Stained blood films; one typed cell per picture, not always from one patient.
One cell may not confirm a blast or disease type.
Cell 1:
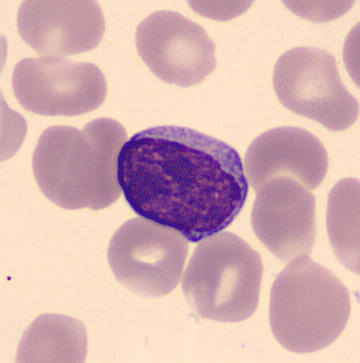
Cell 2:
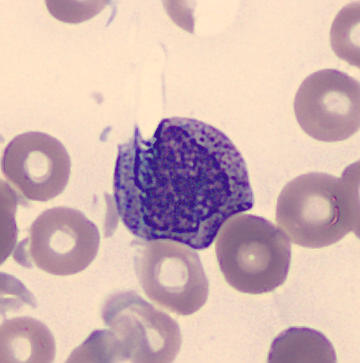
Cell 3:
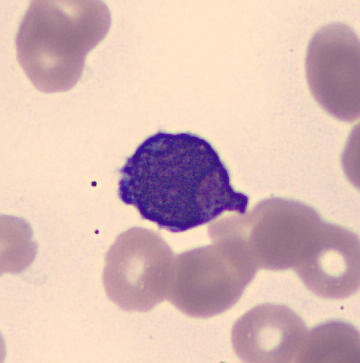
Cell 1: chronic lymphocytic leukemia cell
Cell 2: myelocyte
Cell 3: acute promyelocytic leukemia (AML-M3) cell